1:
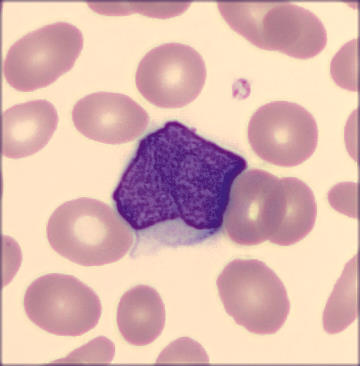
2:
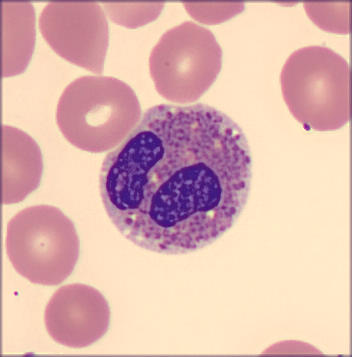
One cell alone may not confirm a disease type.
Separate pictures from peripheral blood smears.
1: lymphoblast
2: eosinophil